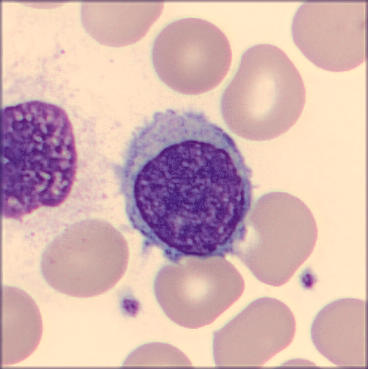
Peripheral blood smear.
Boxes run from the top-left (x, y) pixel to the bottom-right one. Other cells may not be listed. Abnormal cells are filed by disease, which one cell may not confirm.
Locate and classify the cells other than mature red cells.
Lysed cell: (2, 73) to (109, 220)
Marginal zone lymphoma cell: (118, 109) to (255, 261)